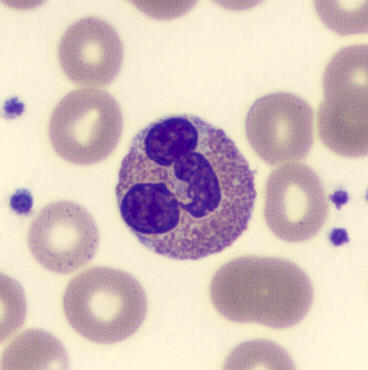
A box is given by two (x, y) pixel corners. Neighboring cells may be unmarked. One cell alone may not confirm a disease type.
Stained blood film.
(114, 110)-(258, 263): eosinophil